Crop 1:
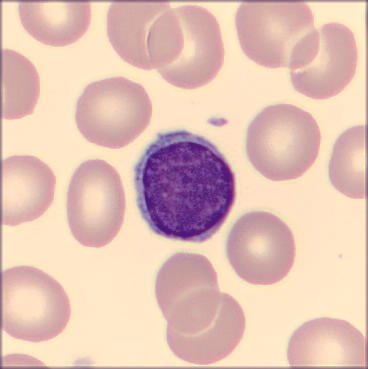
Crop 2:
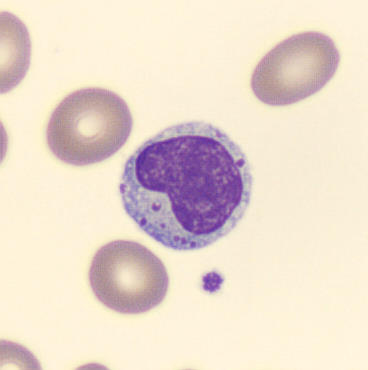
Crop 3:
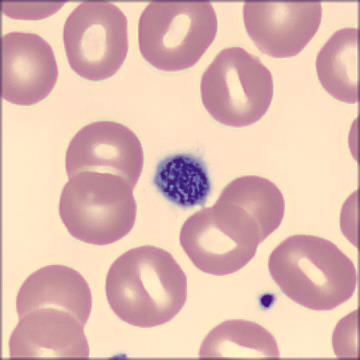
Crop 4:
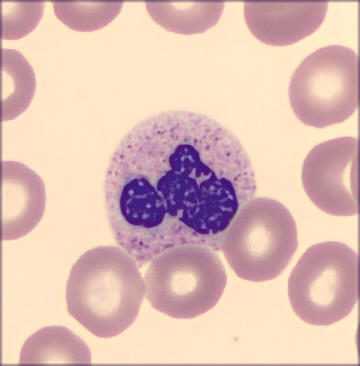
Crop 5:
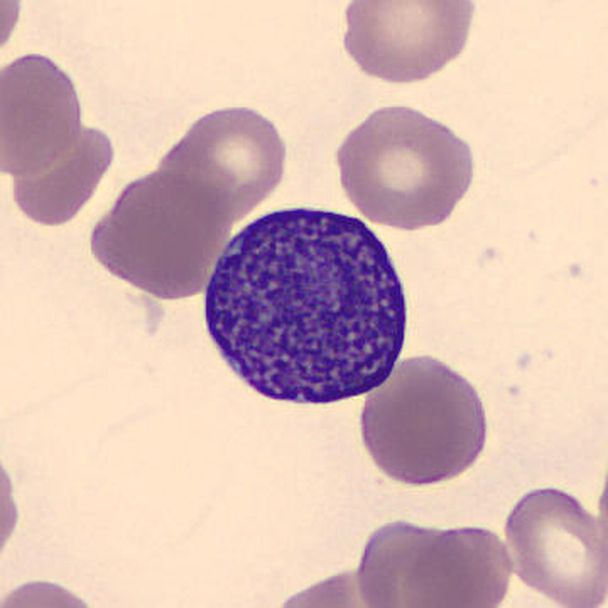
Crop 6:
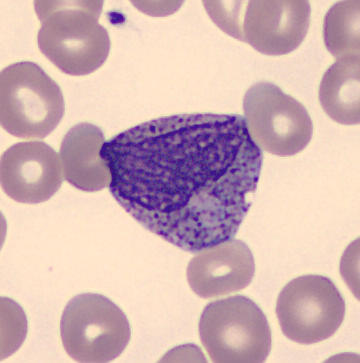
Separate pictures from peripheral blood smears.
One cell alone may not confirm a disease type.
Crop 1: lymphocyte
Crop 2: large granular lymphocyte
Crop 3: giant platelet
Crop 4: neutrophil
Crop 5: myeloblast
Crop 6: myelocyte